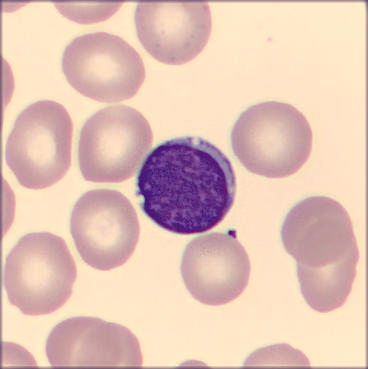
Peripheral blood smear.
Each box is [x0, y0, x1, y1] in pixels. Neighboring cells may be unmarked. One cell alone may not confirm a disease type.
[135, 133, 236, 236]: lymphocyte